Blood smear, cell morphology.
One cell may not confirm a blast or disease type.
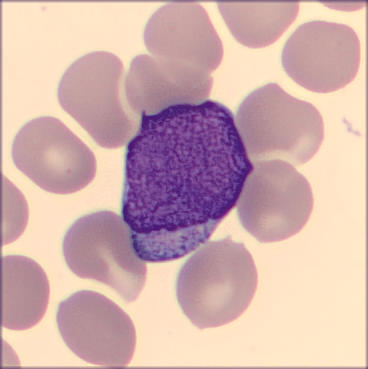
Myeloblast.